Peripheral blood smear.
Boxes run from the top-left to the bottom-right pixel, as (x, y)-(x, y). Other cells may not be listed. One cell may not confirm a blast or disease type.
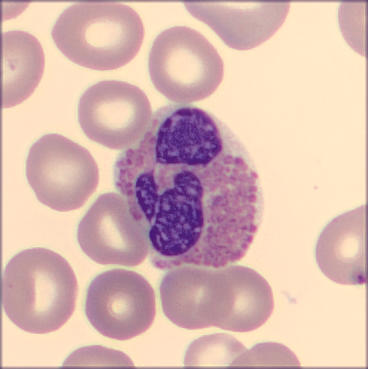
Eosinophil: (113, 105)-(263, 271)